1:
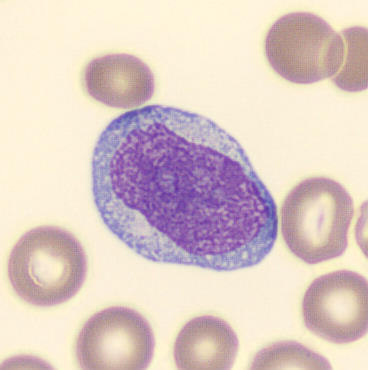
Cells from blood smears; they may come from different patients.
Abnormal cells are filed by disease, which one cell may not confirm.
Monoblast.
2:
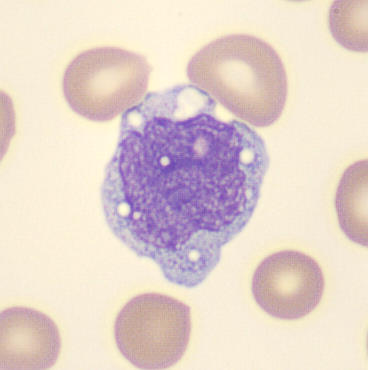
Monocyte.
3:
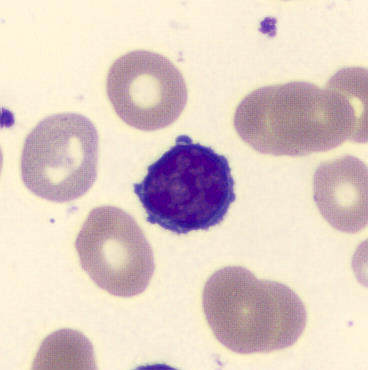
Lymphocyte.
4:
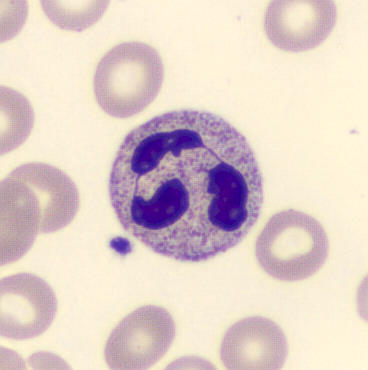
Neutrophil.